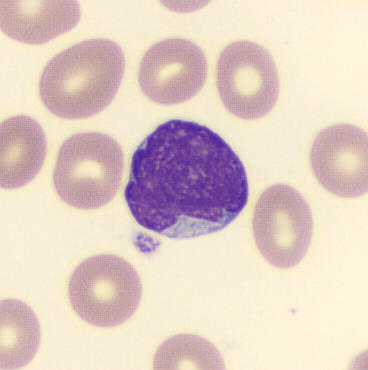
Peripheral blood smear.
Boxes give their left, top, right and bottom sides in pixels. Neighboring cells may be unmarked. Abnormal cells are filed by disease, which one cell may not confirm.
Mantle cell lymphoma cell: left=124, top=115, right=250, bottom=242